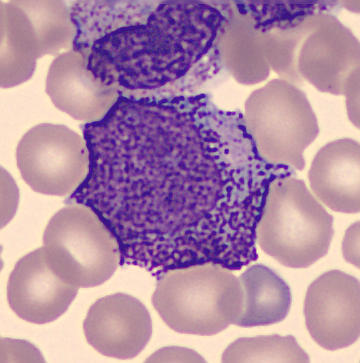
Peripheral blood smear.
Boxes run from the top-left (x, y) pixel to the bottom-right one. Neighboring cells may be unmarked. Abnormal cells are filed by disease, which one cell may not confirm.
Lymphocyte: (59, 0) to (218, 100)
Promyelocyte: (72, 86) to (267, 278)